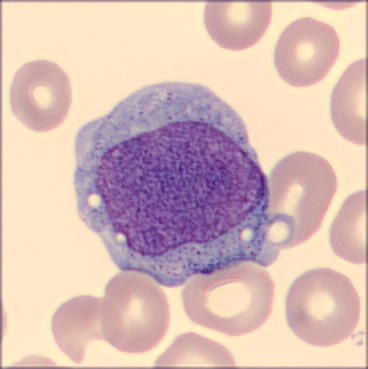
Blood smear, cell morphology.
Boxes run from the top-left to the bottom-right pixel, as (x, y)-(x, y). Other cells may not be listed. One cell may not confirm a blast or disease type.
Monoblast: (74, 79)-(270, 289)